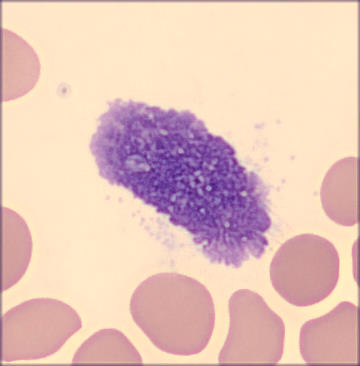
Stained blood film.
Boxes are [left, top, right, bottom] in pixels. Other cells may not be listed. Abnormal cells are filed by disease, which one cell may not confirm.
[87, 99, 271, 270]: lysed cell